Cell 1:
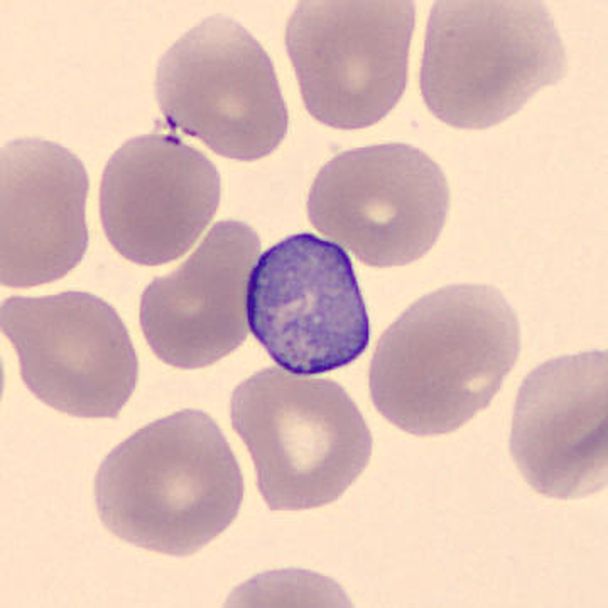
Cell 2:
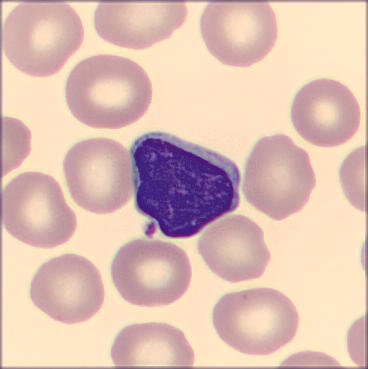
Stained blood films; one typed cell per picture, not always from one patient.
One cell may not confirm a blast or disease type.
Cell 1: giant platelet
Cell 2: chronic lymphocytic leukemia cell